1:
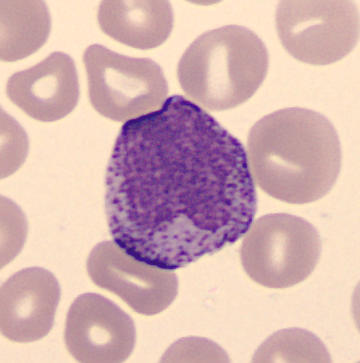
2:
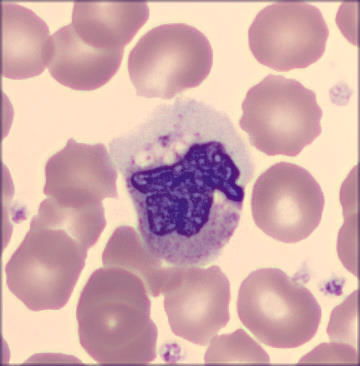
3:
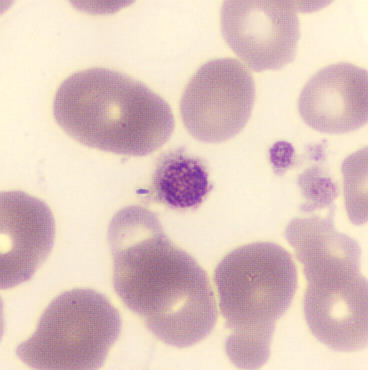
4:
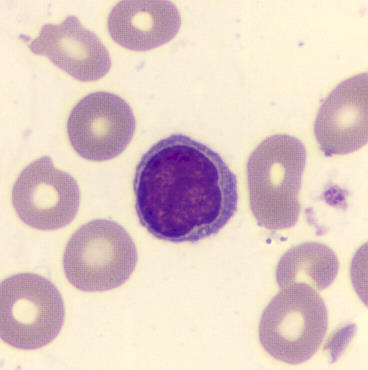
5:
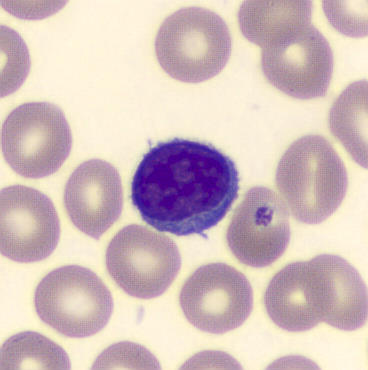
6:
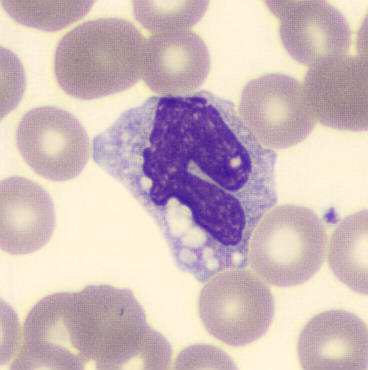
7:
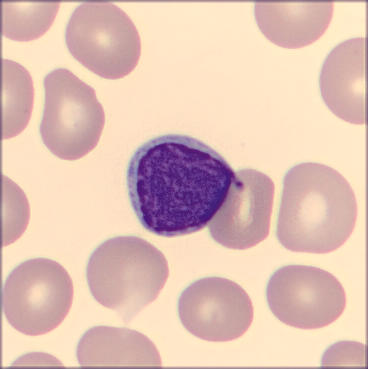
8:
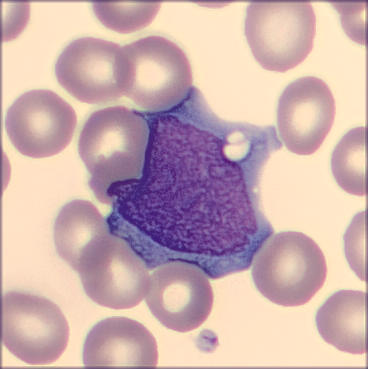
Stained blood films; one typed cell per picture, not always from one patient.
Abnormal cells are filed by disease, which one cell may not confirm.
1: promyelocyte
2: neutrophil
3: giant platelet
4: lymphocyte
5: chronic lymphocytic leukemia cell
6: monocyte
7: chronic lymphocytic leukemia cell
8: monoblast